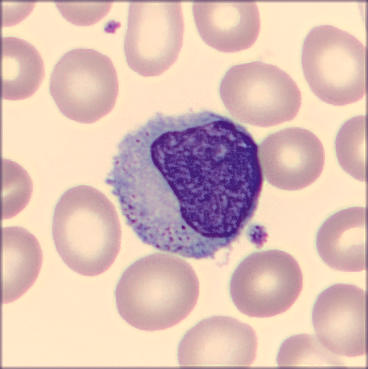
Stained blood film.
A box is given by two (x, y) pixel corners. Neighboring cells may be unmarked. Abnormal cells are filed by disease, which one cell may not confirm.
(107, 106)-(265, 258): large granular lymphocyte